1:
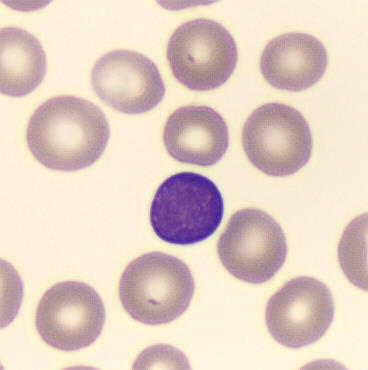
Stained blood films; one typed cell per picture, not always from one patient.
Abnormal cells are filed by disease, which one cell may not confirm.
Follicular lymphoma cell.
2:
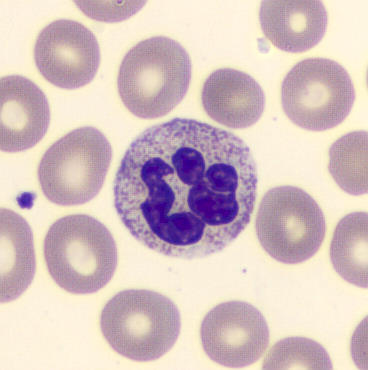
Neutrophil.